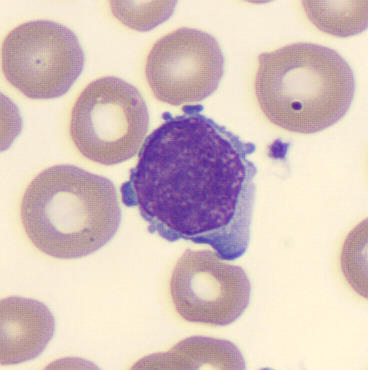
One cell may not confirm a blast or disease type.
Stained blood film.
Marginal zone lymphoma cell.